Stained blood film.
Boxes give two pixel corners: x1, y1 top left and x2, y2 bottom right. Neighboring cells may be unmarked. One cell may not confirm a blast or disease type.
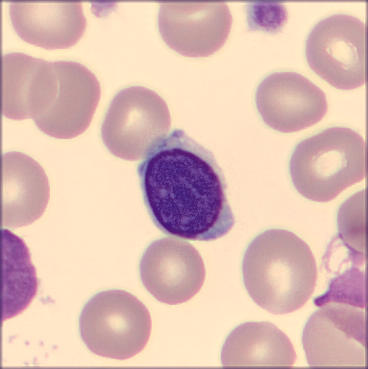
Chronic lymphocytic leukemia cell: x1=0 y1=227 x2=39 y2=322
Chronic lymphocytic leukemia cell: x1=137 y1=127 x2=233 y2=241